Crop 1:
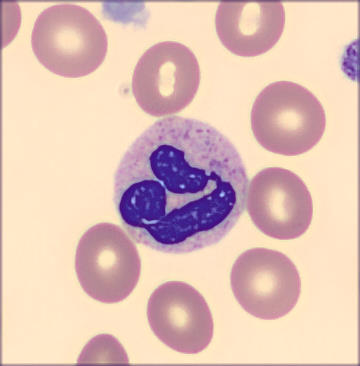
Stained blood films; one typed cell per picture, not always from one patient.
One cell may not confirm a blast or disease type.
Neutrophil.
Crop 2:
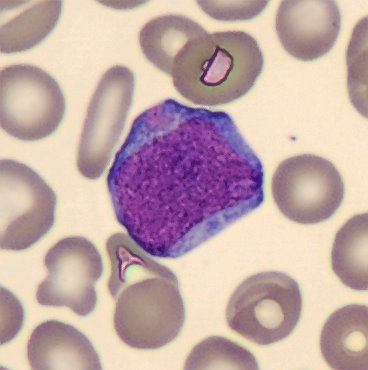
Myeloblast.